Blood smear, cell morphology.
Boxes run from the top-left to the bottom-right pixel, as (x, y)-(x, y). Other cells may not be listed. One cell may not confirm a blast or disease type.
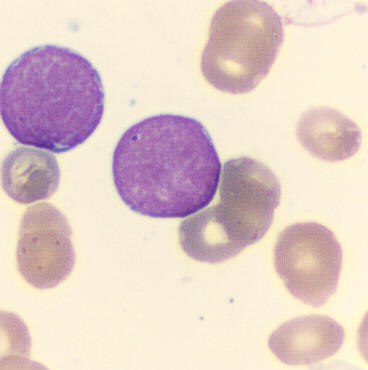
Lymphoblast: (1, 42)-(108, 156)
Lymphoblast: (110, 110)-(223, 221)